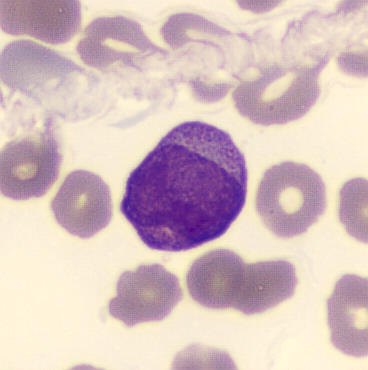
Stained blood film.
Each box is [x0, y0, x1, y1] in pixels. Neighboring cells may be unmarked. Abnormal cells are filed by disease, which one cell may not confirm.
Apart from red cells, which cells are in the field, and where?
Acute promyelocytic leukemia (AML-M3) cell: [119, 119, 252, 254]